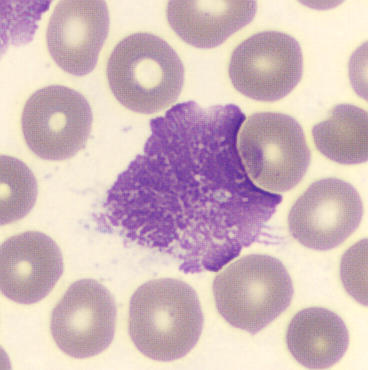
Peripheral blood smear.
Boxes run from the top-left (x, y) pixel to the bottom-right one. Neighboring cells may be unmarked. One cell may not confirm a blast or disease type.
Lysed cell: (90, 99) to (284, 276)